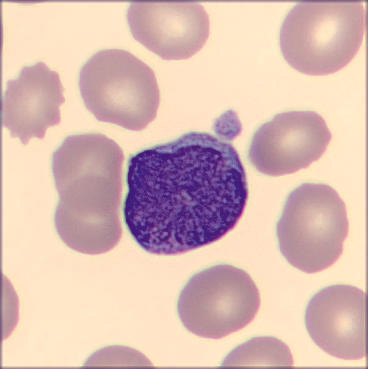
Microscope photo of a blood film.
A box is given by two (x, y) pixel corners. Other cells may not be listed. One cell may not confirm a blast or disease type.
Myeloblast: (122, 128)-(248, 258)